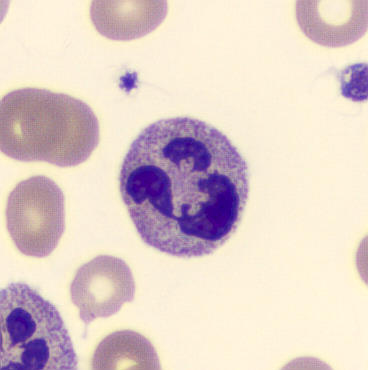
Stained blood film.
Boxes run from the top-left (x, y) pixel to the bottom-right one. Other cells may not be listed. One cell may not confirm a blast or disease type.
(115, 114) to (253, 261): neutrophil